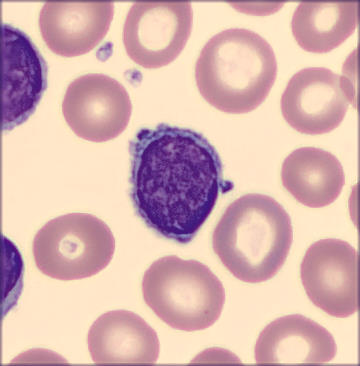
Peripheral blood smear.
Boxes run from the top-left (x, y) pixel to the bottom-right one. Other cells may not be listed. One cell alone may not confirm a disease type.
Chronic lymphocytic leukemia cell: (0, 225) to (25, 331)
Chronic lymphocytic leukemia cell: (126, 122) to (222, 244)